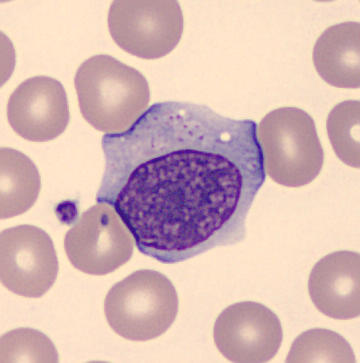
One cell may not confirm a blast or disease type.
Stained blood film.
Classified as a large granular lymphocyte.